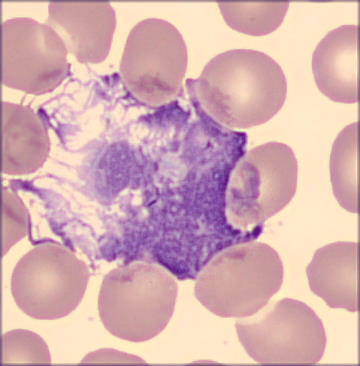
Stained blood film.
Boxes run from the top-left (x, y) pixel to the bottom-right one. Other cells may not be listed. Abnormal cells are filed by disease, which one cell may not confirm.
Lysed cell: (19, 65) to (265, 285)